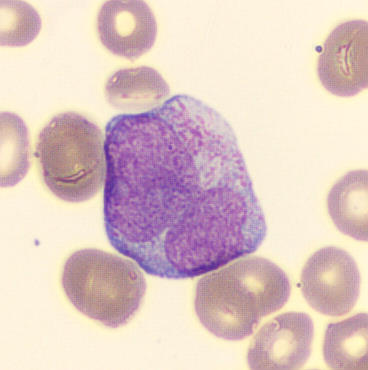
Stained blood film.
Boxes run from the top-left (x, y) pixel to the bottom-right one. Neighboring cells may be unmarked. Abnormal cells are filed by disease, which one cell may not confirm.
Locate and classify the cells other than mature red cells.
Acute promyelocytic leukemia (AML-M3) cell: (96, 90) to (269, 283)